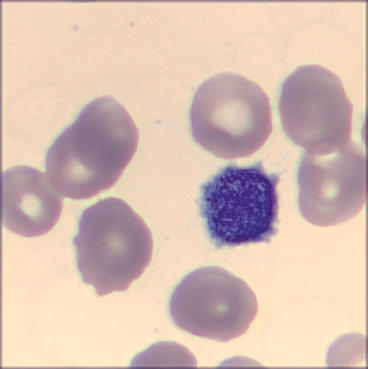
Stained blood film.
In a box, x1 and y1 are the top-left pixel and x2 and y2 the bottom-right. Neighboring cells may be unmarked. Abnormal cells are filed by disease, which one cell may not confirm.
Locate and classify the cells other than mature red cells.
Giant platelet: x1=194 y1=161 x2=281 y2=251